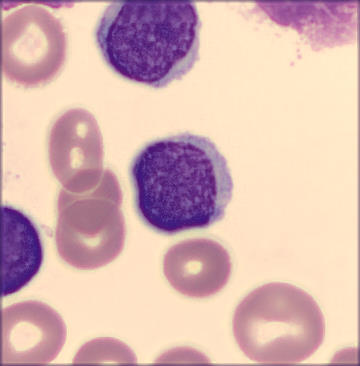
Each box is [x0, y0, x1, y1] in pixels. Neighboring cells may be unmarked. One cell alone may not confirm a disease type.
Stained blood film.
[93, 0, 203, 90]: chronic lymphocytic leukemia cell
[128, 131, 234, 236]: chronic lymphocytic leukemia cell